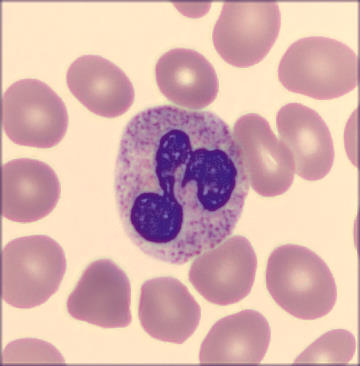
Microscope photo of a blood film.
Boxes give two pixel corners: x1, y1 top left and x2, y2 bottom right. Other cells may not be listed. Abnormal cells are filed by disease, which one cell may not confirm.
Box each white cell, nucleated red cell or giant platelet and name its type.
Neutrophil: x1=110 y1=104 x2=250 y2=265